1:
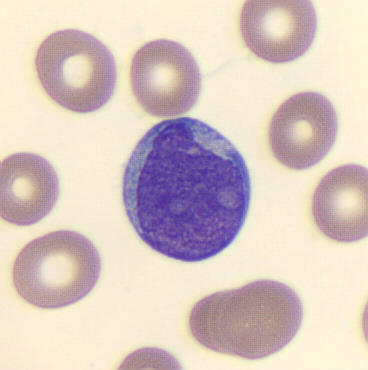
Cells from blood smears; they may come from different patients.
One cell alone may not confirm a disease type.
Myeloblast.
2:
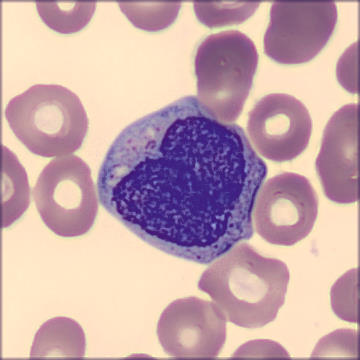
Acute promyelocytic leukemia (AML-M3) cell.
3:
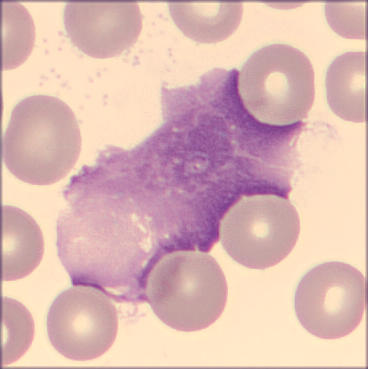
Lysed cell.
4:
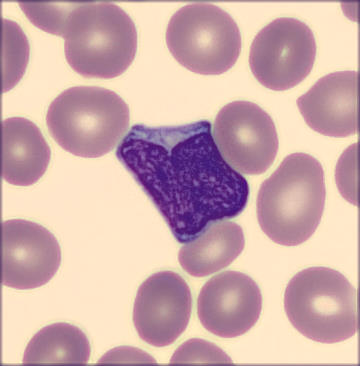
Follicular lymphoma cell.